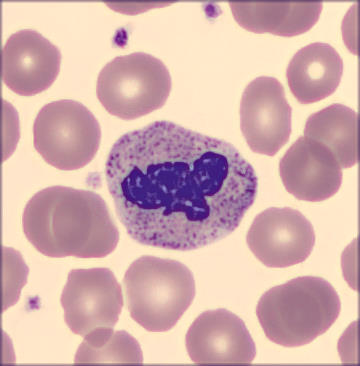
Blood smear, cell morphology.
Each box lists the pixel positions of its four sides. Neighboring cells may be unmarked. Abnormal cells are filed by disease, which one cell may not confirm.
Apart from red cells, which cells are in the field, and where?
Neutrophil: left=103, top=118, right=257, bottom=254